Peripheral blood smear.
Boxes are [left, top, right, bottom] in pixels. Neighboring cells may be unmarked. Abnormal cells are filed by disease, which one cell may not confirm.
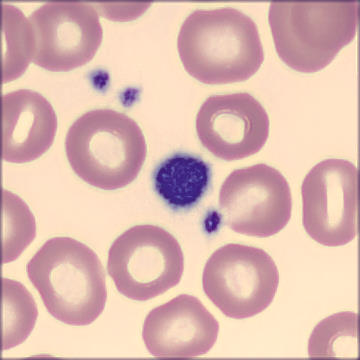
[150, 151, 211, 212]: giant platelet